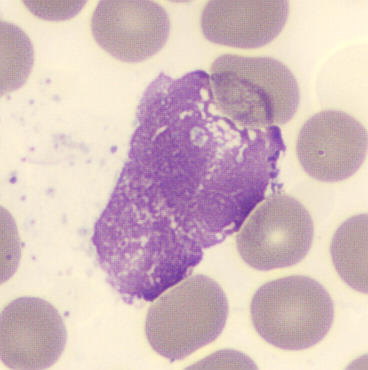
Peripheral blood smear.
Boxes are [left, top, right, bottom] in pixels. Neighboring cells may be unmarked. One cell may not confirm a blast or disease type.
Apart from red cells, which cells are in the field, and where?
Lysed cell: [93, 67, 282, 304]